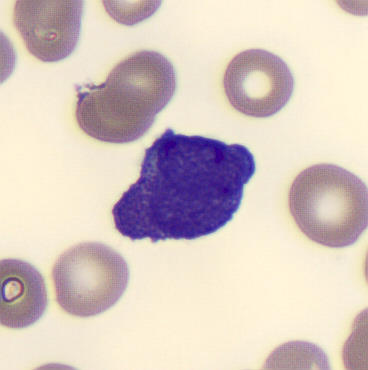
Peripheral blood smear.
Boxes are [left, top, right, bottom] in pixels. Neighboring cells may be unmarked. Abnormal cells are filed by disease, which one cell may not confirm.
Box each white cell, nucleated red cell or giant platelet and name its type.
Acute promyelocytic leukemia (AML-M3) cell: [111, 127, 259, 243]